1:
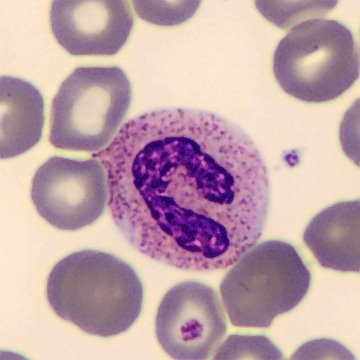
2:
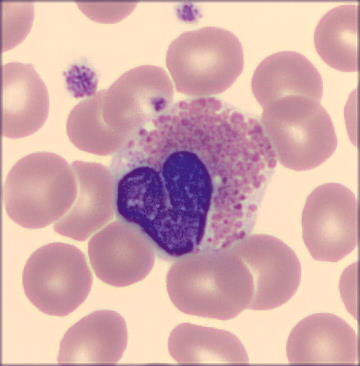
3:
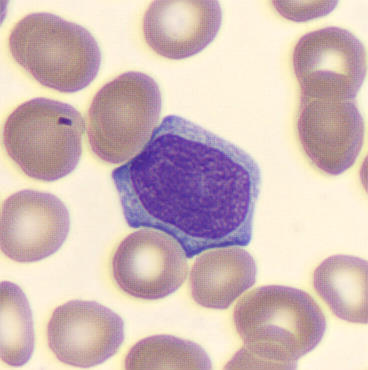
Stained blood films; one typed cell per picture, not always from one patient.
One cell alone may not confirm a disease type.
1: neutrophil
2: eosinophil
3: lymphoblast